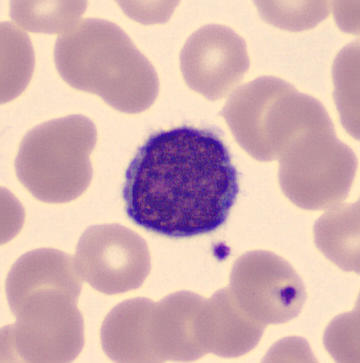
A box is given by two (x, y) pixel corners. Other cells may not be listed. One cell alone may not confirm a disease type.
Stained blood film.
(121, 125)-(240, 238): marginal zone lymphoma cell